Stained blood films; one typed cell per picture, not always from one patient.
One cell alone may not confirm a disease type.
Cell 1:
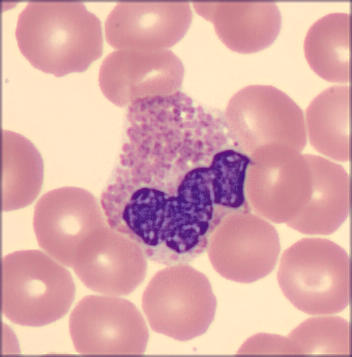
Eosinophil.
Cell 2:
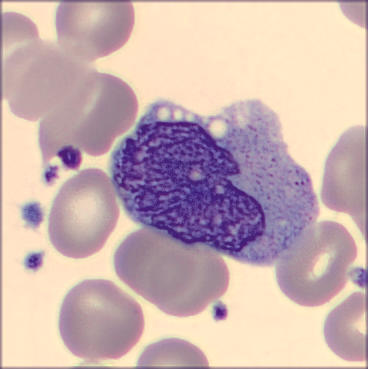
Monocyte.
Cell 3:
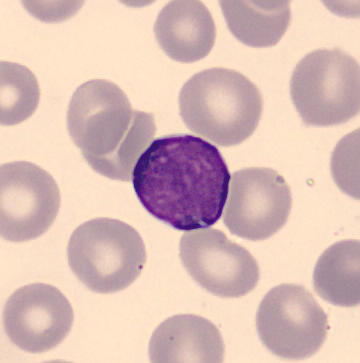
Follicular lymphoma cell.
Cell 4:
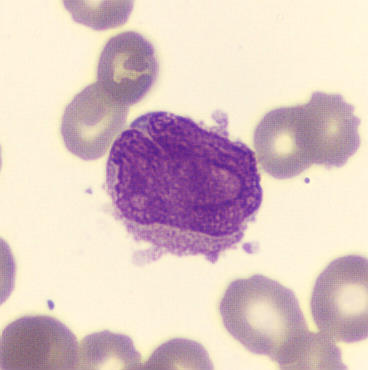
Acute promyelocytic leukemia (AML-M3) cell.
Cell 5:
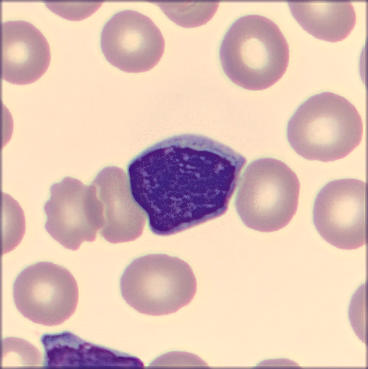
Chronic lymphocytic leukemia cell.
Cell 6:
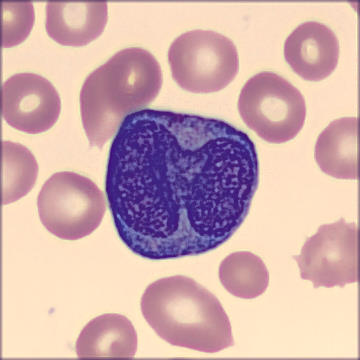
Acute promyelocytic leukemia (AML-M3) cell.
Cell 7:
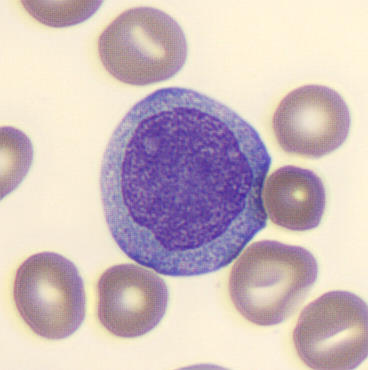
Monoblast.
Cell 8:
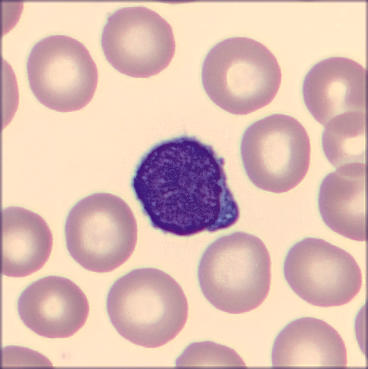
Lymphocyte.